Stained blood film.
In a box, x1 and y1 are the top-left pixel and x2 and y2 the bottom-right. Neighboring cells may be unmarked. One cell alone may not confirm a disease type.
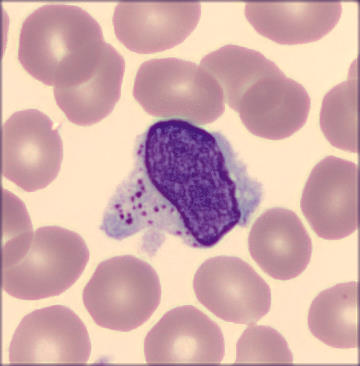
Large granular lymphocyte: x1=109 y1=117 x2=260 y2=252